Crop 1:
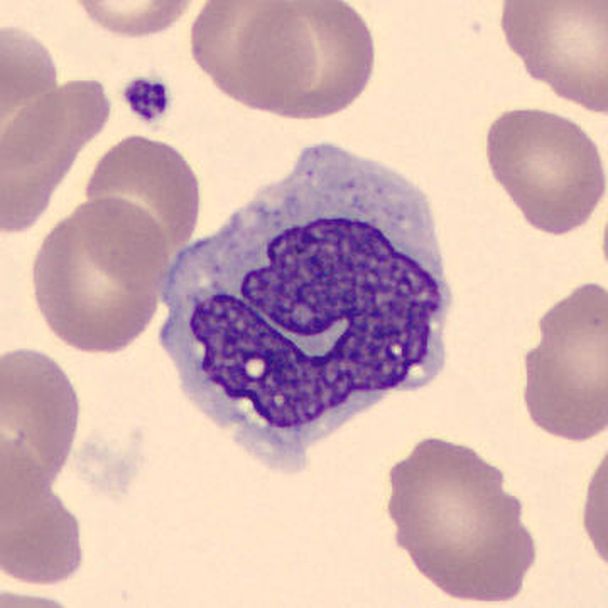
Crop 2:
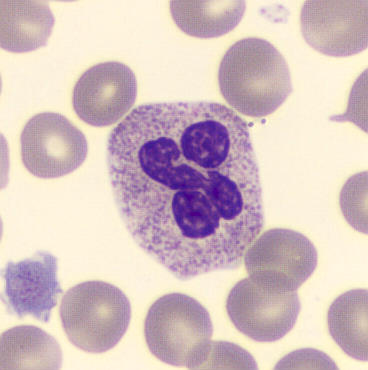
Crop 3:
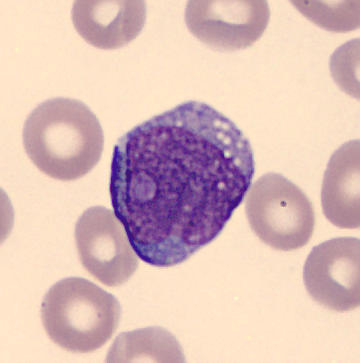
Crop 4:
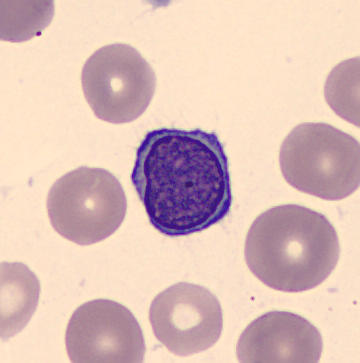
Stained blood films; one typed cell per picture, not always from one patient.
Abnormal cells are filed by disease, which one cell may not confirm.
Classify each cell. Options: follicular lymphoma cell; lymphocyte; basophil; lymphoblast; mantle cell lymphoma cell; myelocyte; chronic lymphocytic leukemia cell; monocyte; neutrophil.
Crop 1: monocyte
Crop 2: neutrophil
Crop 3: lymphoblast
Crop 4: chronic lymphocytic leukemia cell